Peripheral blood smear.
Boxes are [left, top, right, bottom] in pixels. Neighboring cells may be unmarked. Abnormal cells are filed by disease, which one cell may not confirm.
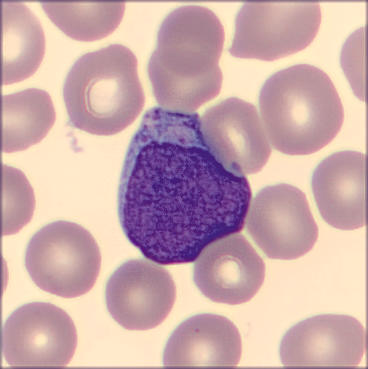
Myeloblast: [113, 107, 250, 265]